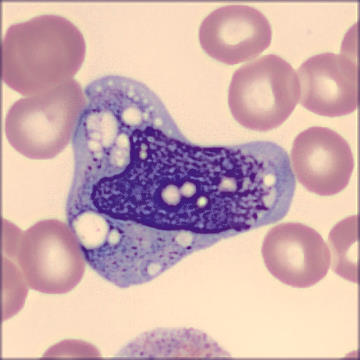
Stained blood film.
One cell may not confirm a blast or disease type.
Cell type: monocyte.